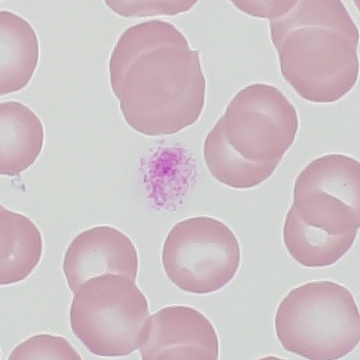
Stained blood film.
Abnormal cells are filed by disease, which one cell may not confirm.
Giant platelet.